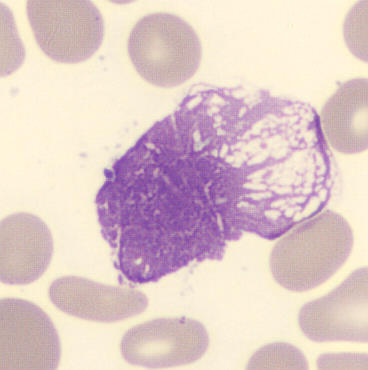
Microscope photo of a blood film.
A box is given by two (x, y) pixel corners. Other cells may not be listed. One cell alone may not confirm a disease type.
Lysed cell: (96, 76)-(341, 287)